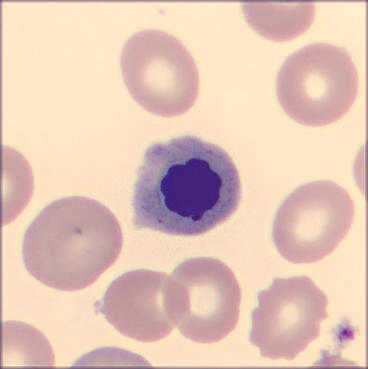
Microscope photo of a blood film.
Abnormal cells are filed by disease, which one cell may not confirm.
The cell is an erythroblast.